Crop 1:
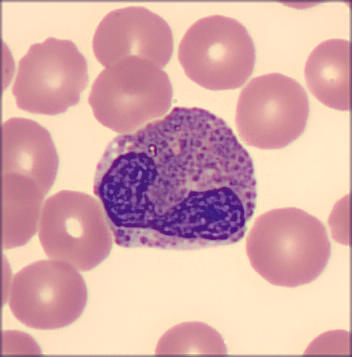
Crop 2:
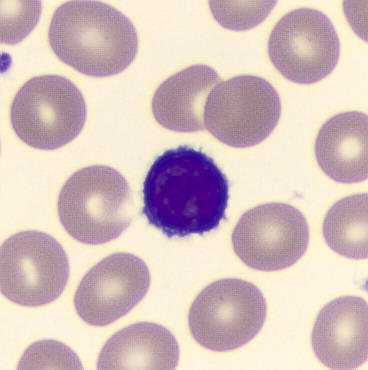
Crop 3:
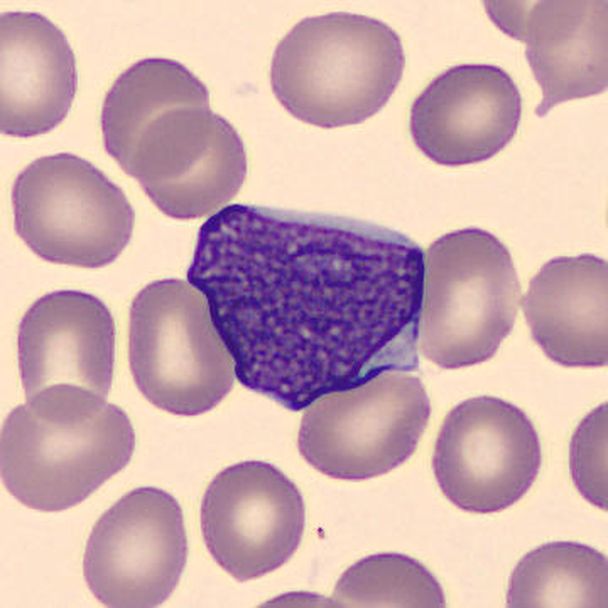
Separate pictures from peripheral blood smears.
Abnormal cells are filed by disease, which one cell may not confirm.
Crop 1: eosinophil
Crop 2: lymphocyte
Crop 3: undifferentiated blast